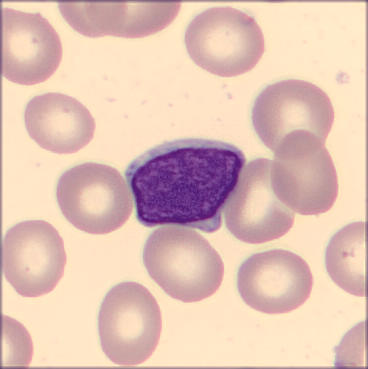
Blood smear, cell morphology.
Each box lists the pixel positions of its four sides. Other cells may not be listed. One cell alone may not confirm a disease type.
left=124, top=134, right=244, bottom=232: lymphocyte